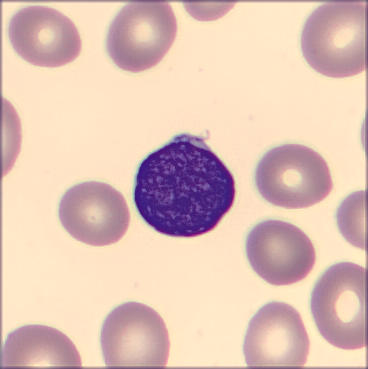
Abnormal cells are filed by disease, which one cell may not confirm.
Blood smear, cell morphology.
The cell is a lymphoblast.